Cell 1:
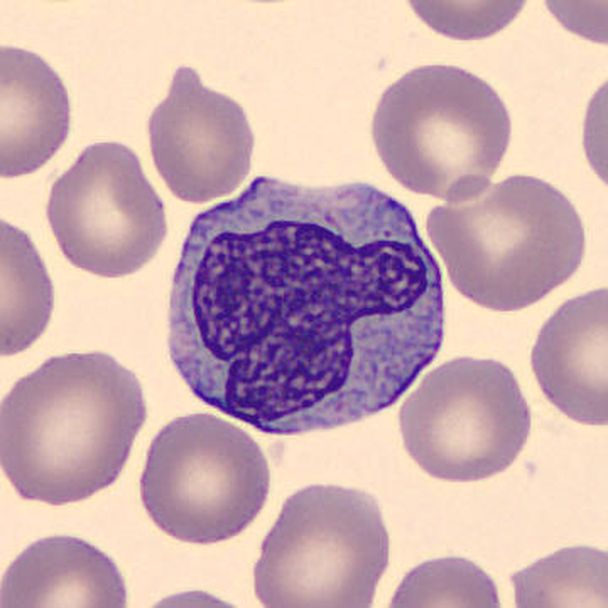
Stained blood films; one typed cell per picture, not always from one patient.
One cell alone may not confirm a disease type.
Monocyte.
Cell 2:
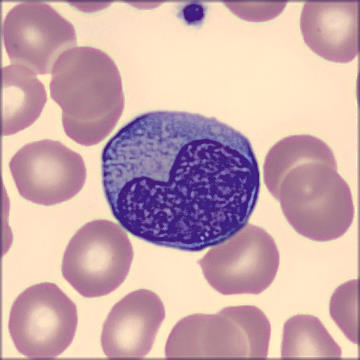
Hyperbasophilic/activated lymphocyte.
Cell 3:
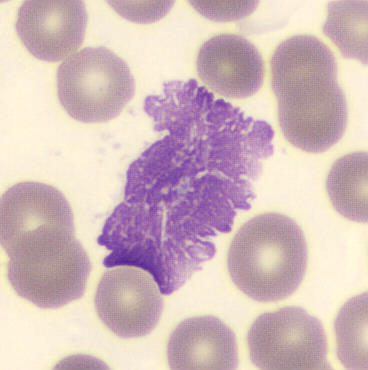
Lysed cell.
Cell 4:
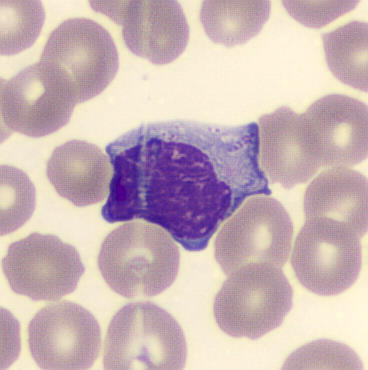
Hyperbasophilic/activated lymphocyte.